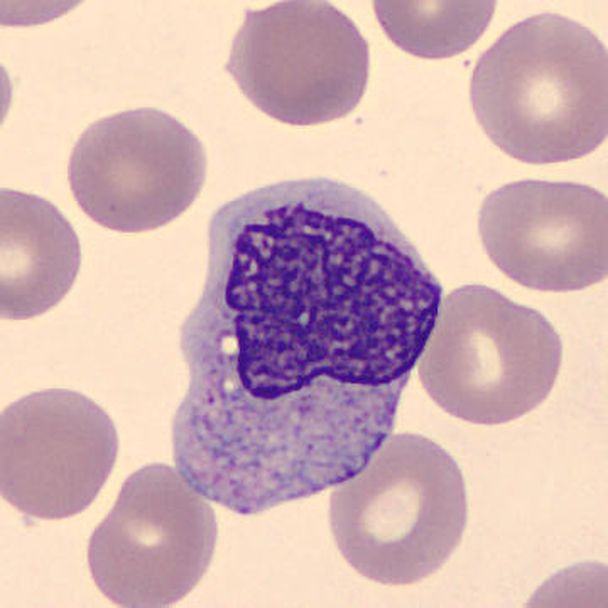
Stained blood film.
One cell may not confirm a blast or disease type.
Classified as a large granular lymphocyte.